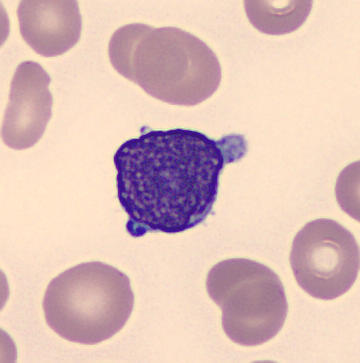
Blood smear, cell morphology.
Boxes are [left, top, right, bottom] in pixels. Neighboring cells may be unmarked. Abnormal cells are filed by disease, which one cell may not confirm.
[110, 124, 223, 236]: lymphoblast